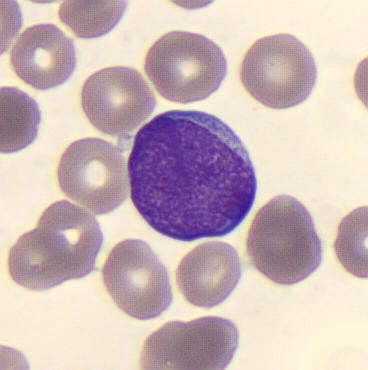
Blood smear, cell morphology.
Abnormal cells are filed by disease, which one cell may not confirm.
Classified as a myeloblast.